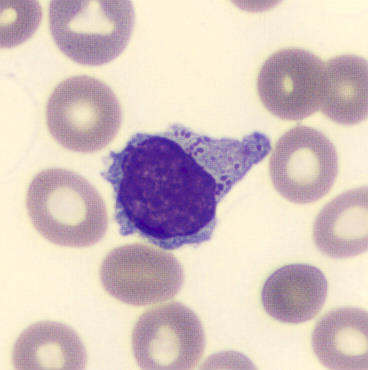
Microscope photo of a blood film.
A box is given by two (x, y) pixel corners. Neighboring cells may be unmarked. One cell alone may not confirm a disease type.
(101, 121)-(271, 252): large granular lymphocyte